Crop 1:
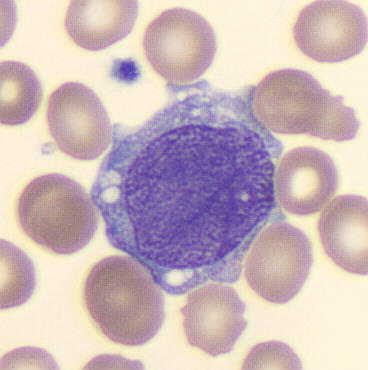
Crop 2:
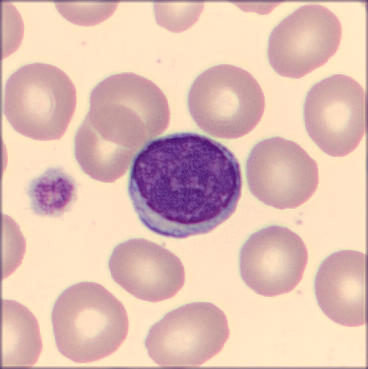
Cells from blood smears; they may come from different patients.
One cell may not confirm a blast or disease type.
Crop 1: monoblast
Crop 2: lymphocyte